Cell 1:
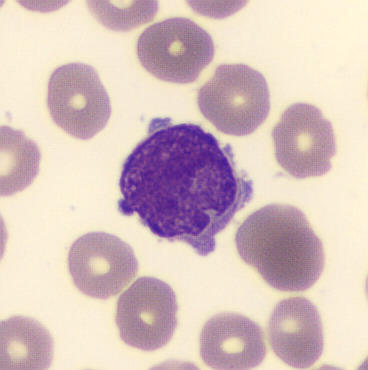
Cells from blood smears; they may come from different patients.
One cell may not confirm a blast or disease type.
Acute promyelocytic leukemia (AML-M3) cell.
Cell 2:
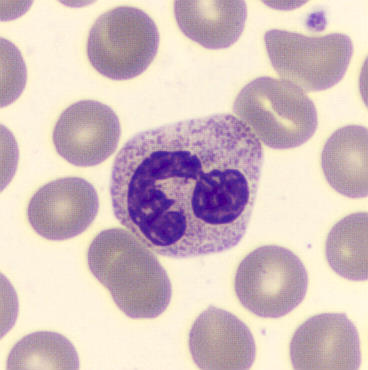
Neutrophil.
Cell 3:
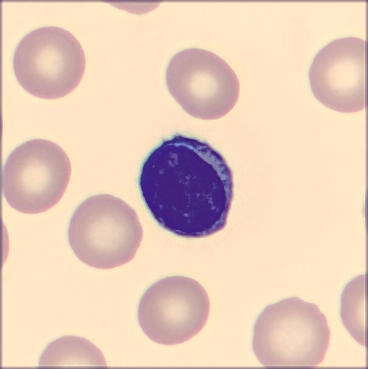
Chronic lymphocytic leukemia cell.
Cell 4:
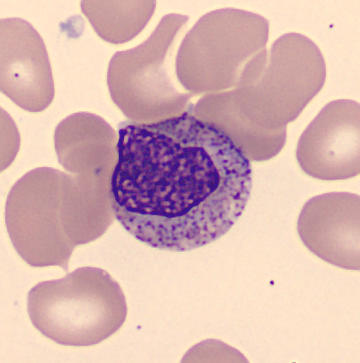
Myelocyte.